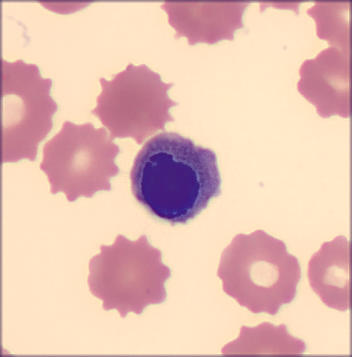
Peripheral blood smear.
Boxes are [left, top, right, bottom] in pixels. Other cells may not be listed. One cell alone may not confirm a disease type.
Erythroblast: [128, 130, 222, 226]